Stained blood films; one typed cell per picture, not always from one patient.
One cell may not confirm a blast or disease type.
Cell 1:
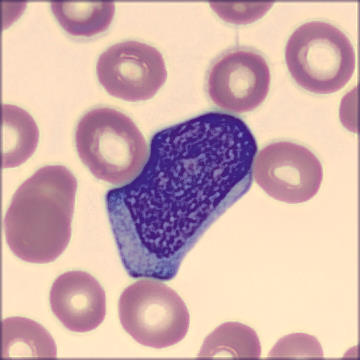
Undifferentiated blast.
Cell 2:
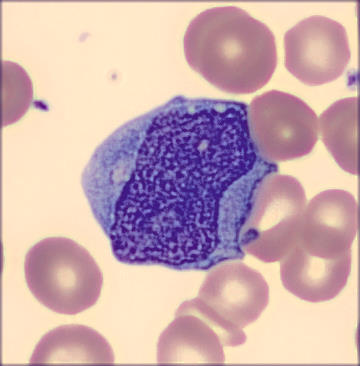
Myeloblast.
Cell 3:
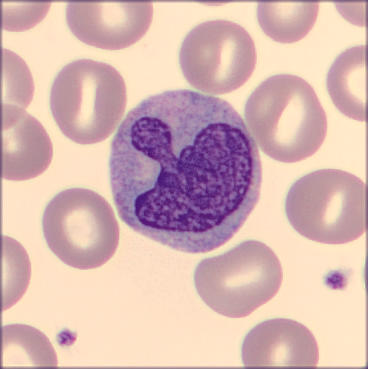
Monocyte.
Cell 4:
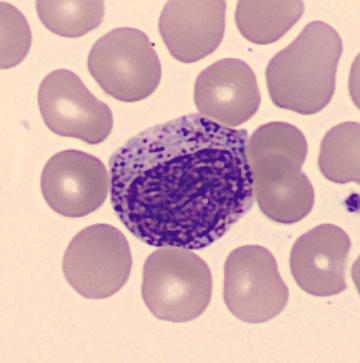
Myelocyte.
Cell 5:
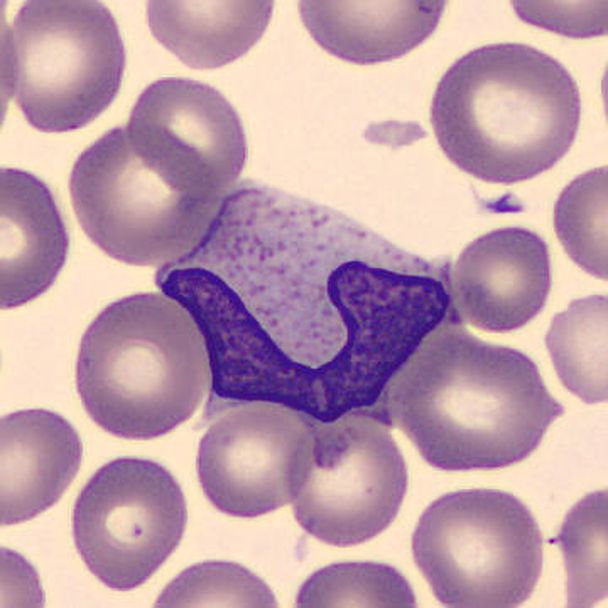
Metamyelocyte.
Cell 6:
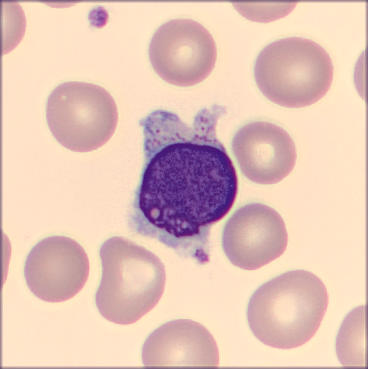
Large granular lymphocyte.
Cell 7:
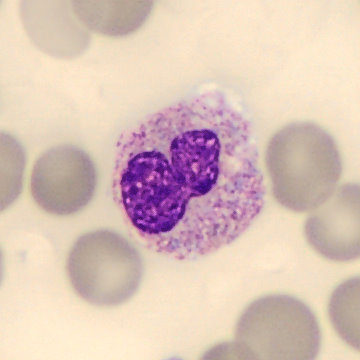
Neutrophil.
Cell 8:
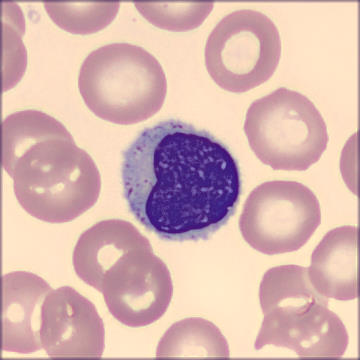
Large granular lymphocyte.